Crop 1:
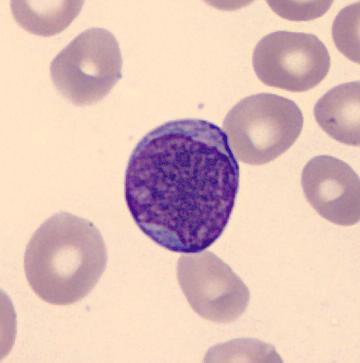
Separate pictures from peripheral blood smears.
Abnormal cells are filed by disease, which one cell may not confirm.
Lymphoblast.
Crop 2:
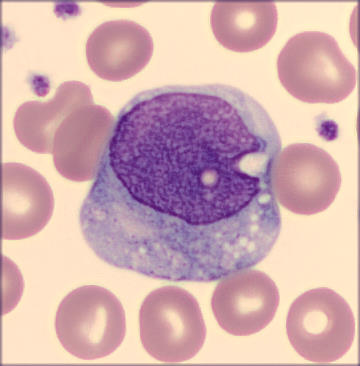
Monocyte.
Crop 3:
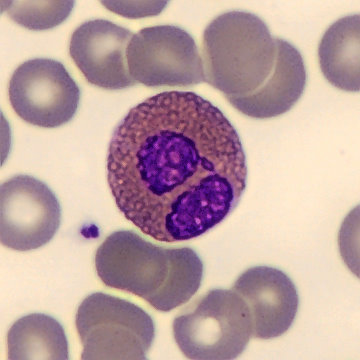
Eosinophil.
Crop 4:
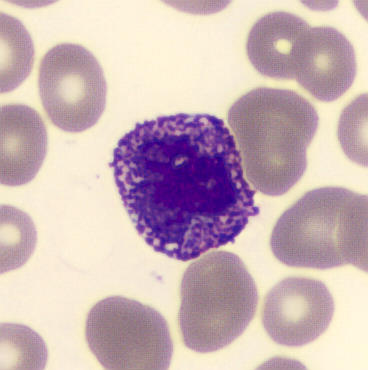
Basophil.